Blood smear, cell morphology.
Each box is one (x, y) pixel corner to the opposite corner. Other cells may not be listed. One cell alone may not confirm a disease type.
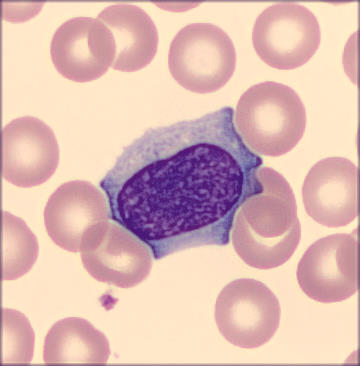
(65, 85) to (226, 233): hyperbasophilic/activated lymphocyte